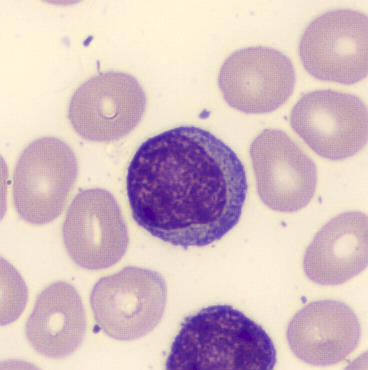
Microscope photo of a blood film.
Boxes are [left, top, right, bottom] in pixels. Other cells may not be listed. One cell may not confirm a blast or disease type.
Lymphoblast: [124, 123, 250, 251]